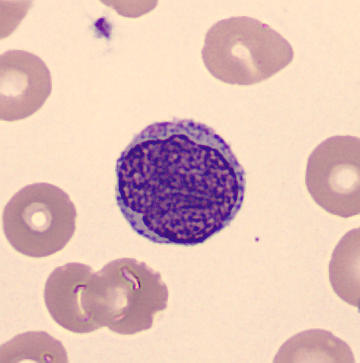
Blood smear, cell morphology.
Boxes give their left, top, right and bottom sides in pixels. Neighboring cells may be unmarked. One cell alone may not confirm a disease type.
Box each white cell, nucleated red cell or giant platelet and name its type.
Monoblast: left=111, top=116, right=247, bottom=248